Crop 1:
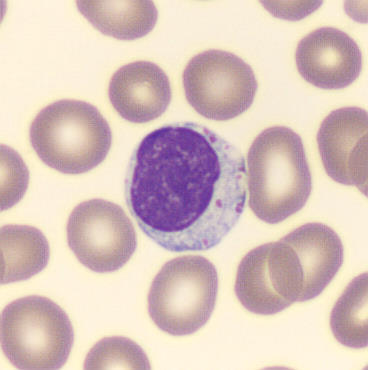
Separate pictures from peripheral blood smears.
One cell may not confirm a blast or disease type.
Large granular lymphocyte.
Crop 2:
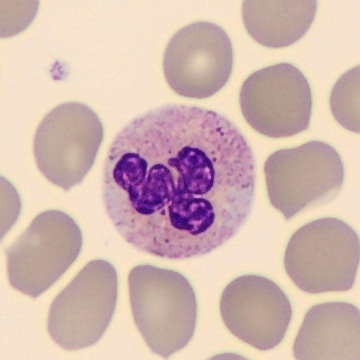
Neutrophil.